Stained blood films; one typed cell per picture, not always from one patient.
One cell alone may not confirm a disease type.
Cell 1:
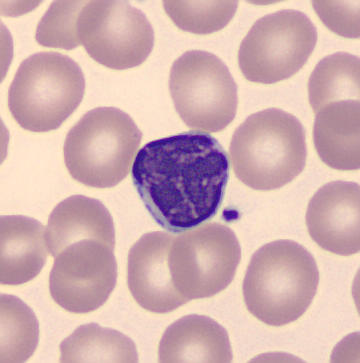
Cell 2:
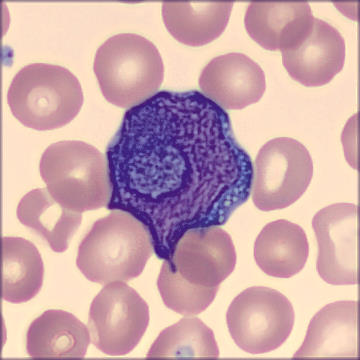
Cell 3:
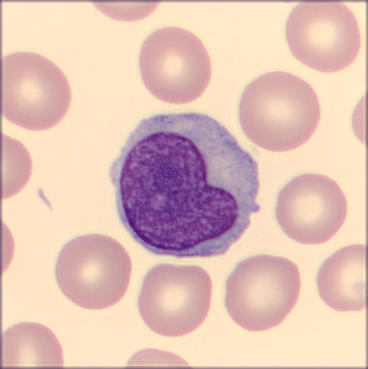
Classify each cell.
Cell 1: chronic lymphocytic leukemia cell
Cell 2: lymphoblast
Cell 3: hyperbasophilic/activated lymphocyte